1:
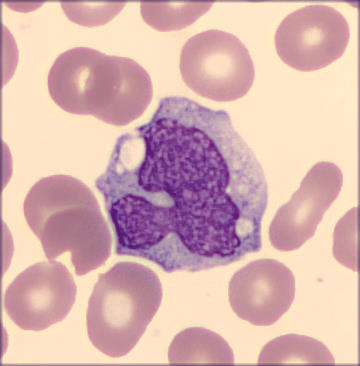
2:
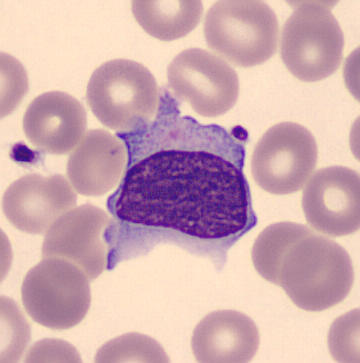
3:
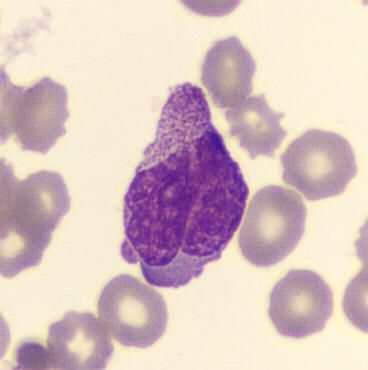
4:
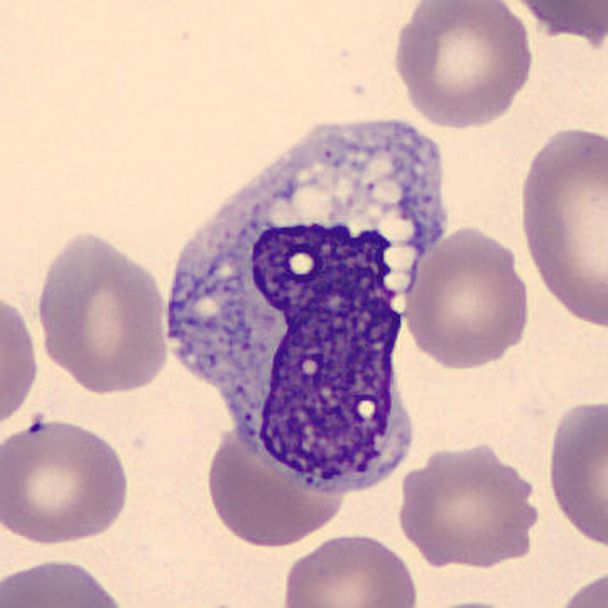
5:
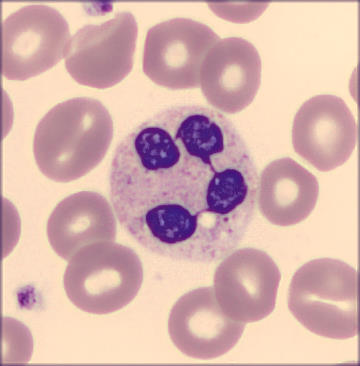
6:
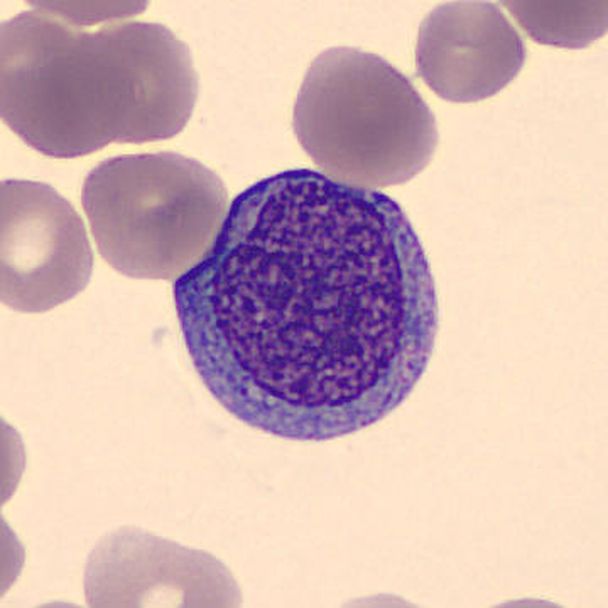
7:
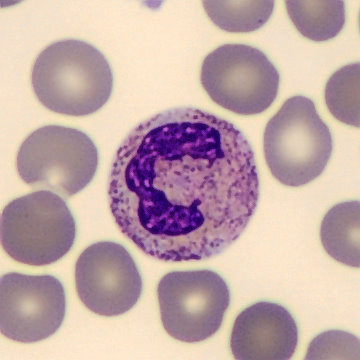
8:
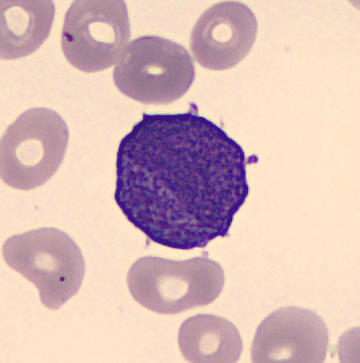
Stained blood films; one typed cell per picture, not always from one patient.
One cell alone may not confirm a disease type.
1: monocyte
2: hyperbasophilic/activated lymphocyte
3: acute promyelocytic leukemia (AML-M3) cell
4: monocyte
5: neutrophil
6: myeloblast
7: neutrophil
8: acute promyelocytic leukemia (AML-M3) cell